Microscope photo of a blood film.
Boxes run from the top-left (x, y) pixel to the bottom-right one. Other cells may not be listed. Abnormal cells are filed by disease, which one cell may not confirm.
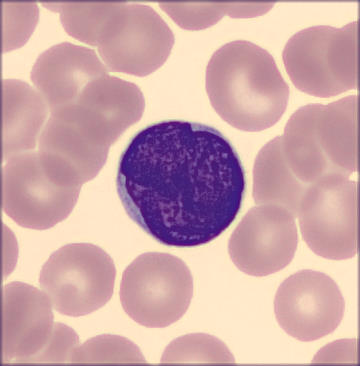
Sézary cell: (114, 118) to (247, 248)